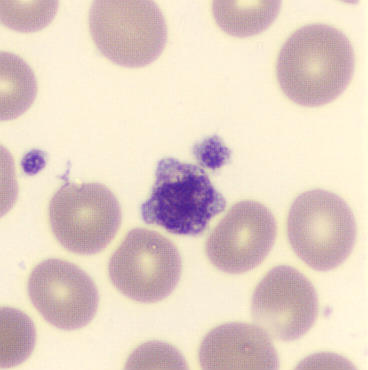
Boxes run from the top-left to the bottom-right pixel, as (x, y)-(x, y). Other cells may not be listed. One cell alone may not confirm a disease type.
Peripheral blood smear.
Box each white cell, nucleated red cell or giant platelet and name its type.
Giant platelet: (138, 154)-(226, 237)